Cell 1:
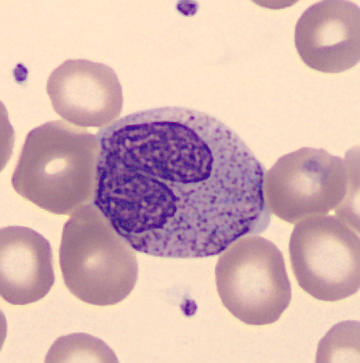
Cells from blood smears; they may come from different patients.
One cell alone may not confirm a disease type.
Metamyelocyte.
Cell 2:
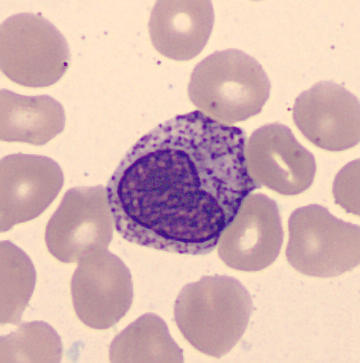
Metamyelocyte.
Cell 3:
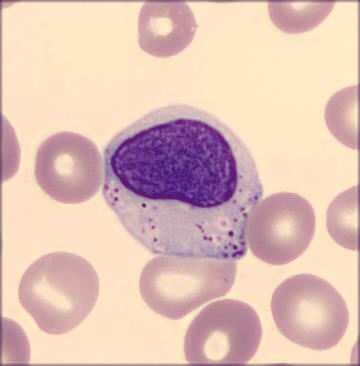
Large granular lymphocyte.
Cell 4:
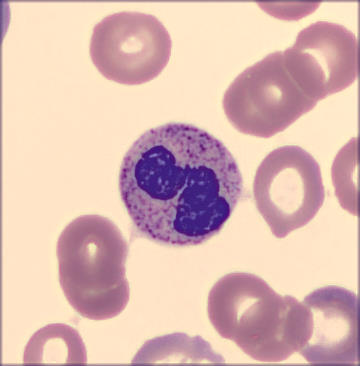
Neutrophil.
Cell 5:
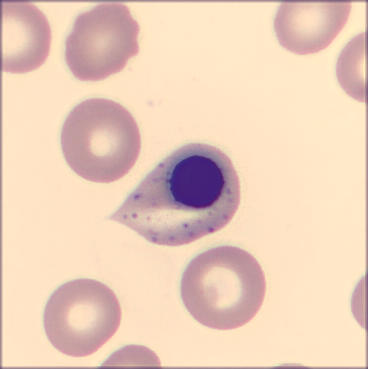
Erythroblast.
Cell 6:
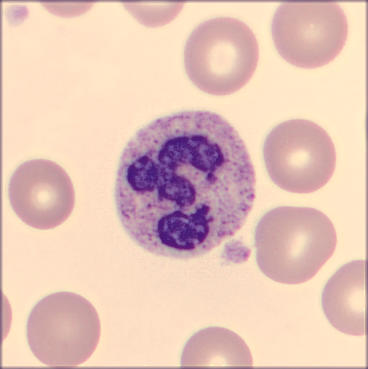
Neutrophil.